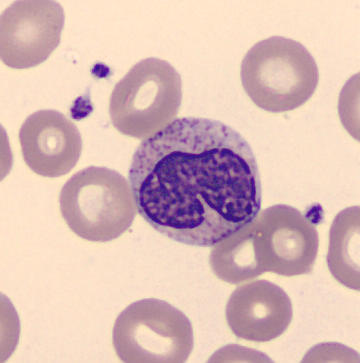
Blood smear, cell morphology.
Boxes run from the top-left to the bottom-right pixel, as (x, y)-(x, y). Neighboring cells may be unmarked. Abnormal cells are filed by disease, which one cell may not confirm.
(128, 115)-(260, 248): metamyelocyte